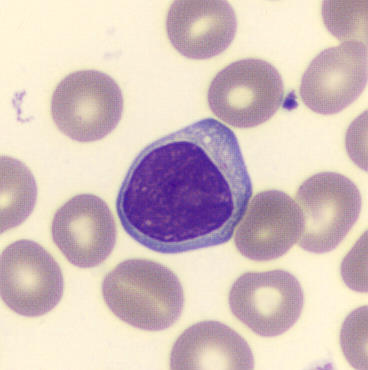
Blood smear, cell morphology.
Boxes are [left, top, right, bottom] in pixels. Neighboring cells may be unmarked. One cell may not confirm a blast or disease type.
Hyperbasophilic/activated lymphocyte: [112, 117, 255, 258]